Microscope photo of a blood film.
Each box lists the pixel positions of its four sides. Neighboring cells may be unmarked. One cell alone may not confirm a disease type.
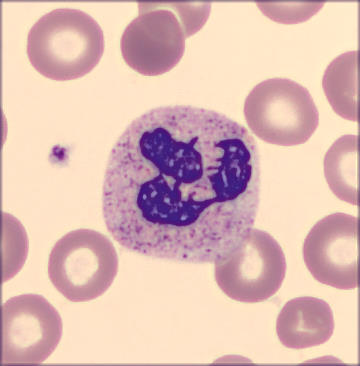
Neutrophil: left=100, top=104, right=262, bottom=266